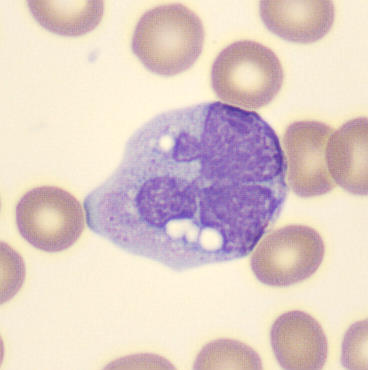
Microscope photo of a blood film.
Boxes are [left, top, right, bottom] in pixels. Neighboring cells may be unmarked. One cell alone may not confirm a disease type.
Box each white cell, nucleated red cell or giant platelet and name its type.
Monocyte: [80, 97, 293, 275]